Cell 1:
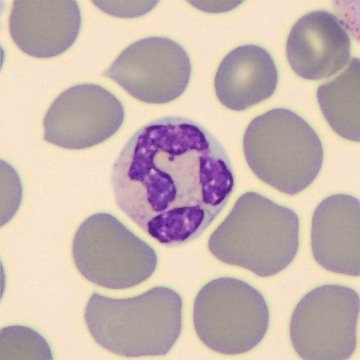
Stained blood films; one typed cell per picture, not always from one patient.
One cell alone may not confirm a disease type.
Neutrophil.
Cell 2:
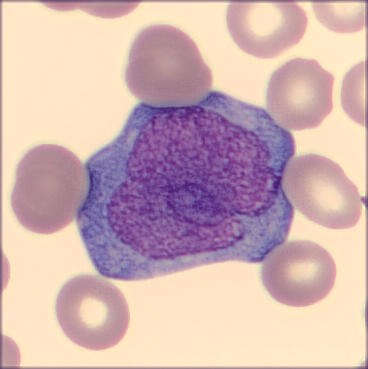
Lymphocyte.
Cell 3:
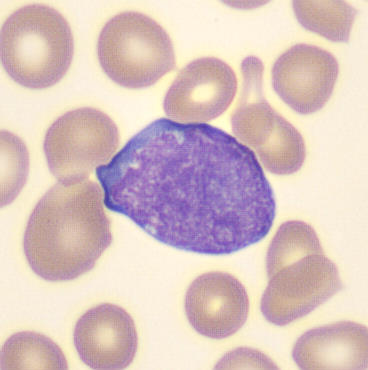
Undifferentiated blast.